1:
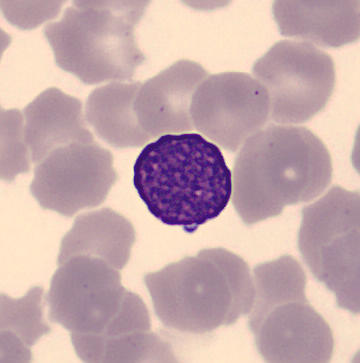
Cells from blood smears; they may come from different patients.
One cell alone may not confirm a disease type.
Follicular lymphoma cell.
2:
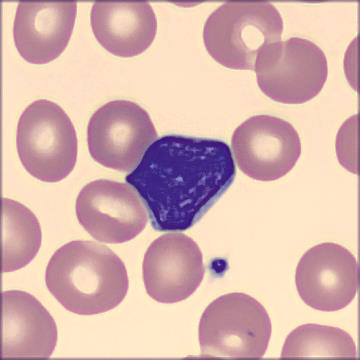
Chronic lymphocytic leukemia cell.